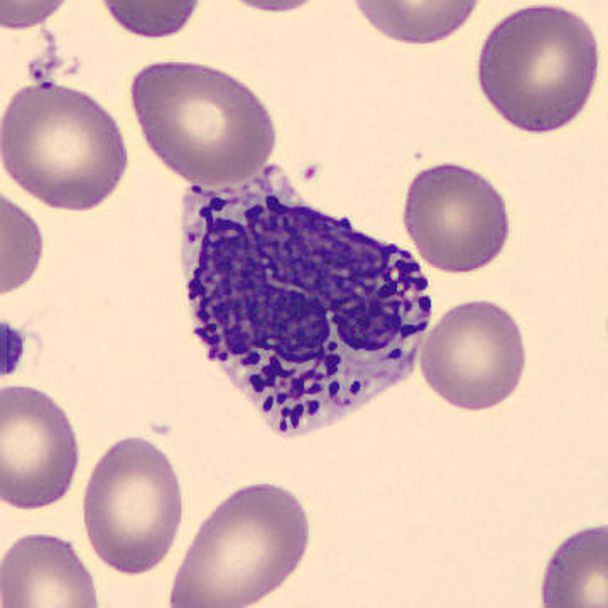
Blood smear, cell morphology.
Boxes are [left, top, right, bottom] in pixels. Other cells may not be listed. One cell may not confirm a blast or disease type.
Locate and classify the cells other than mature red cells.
Basophil: [179, 161, 433, 438]